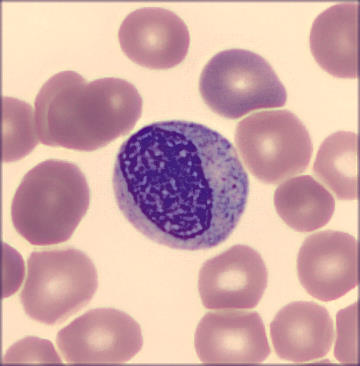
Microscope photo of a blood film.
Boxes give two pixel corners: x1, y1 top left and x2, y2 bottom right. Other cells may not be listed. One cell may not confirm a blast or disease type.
x1=109 y1=118 x2=249 y2=254: myelocyte